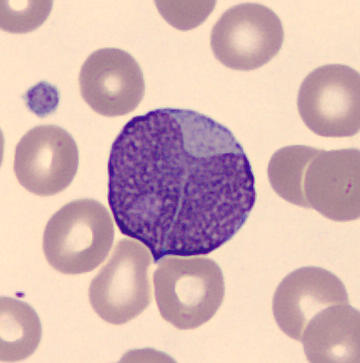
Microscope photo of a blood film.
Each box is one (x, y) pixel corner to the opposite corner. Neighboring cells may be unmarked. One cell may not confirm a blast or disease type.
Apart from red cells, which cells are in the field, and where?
Myeloblast: (104, 105) to (256, 262)